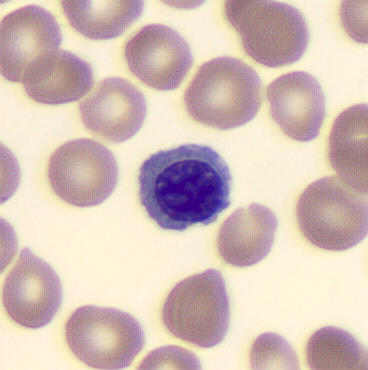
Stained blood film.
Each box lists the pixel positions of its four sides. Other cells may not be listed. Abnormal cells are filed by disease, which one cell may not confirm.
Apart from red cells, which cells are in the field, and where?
Erythroblast: left=135, top=139, right=237, bottom=232